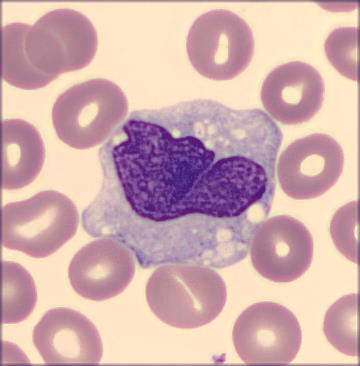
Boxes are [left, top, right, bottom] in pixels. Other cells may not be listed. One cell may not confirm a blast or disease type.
Blood smear, cell morphology.
Monocyte: [88, 96, 283, 270]